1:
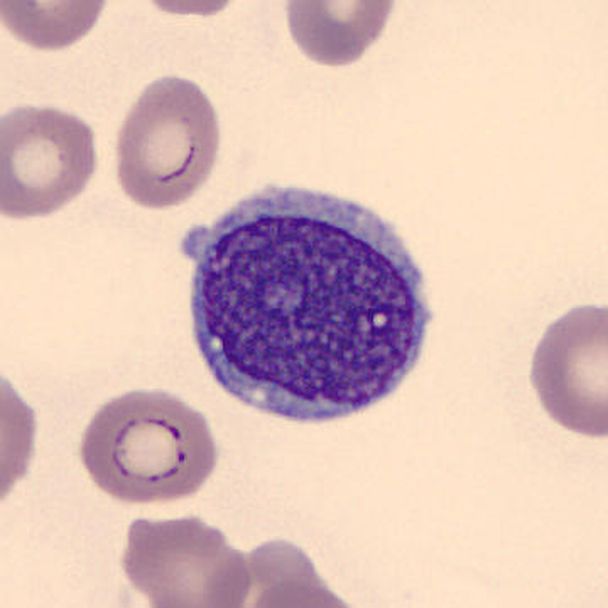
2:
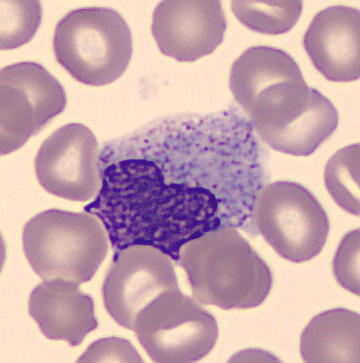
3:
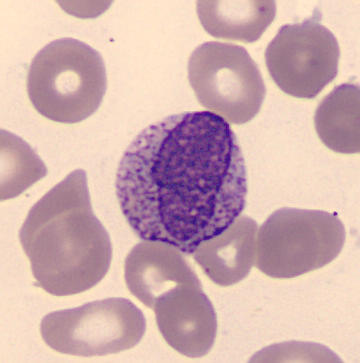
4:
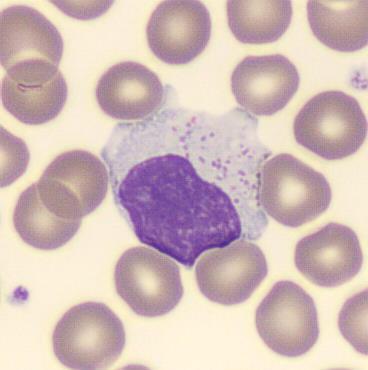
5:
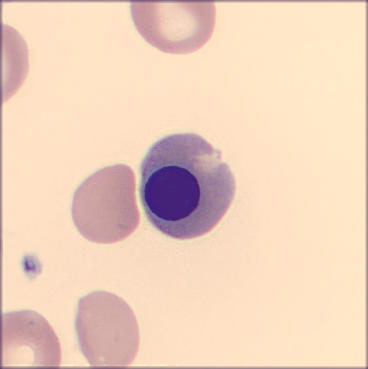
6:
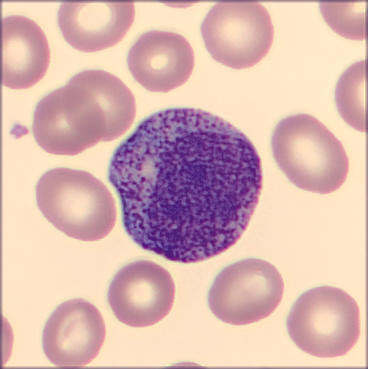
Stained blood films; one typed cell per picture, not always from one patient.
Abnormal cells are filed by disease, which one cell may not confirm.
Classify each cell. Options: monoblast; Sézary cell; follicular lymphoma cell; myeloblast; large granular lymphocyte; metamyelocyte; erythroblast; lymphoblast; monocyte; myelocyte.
1: myeloblast
2: metamyelocyte
3: myelocyte
4: large granular lymphocyte
5: erythroblast
6: myelocyte